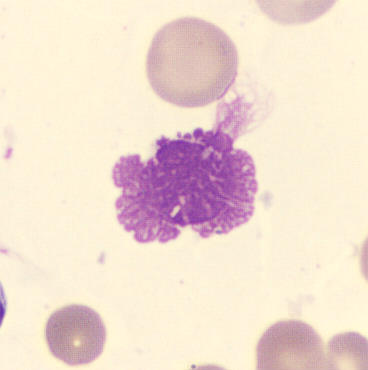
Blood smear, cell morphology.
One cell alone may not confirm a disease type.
The cell is a lysed cell.